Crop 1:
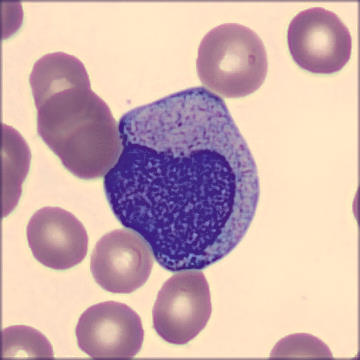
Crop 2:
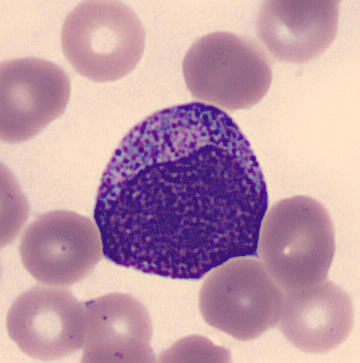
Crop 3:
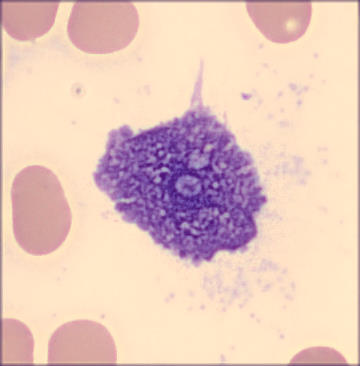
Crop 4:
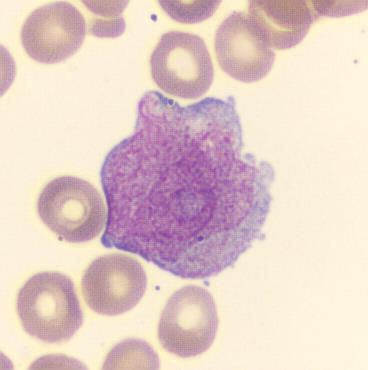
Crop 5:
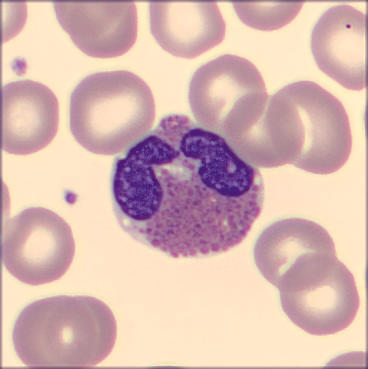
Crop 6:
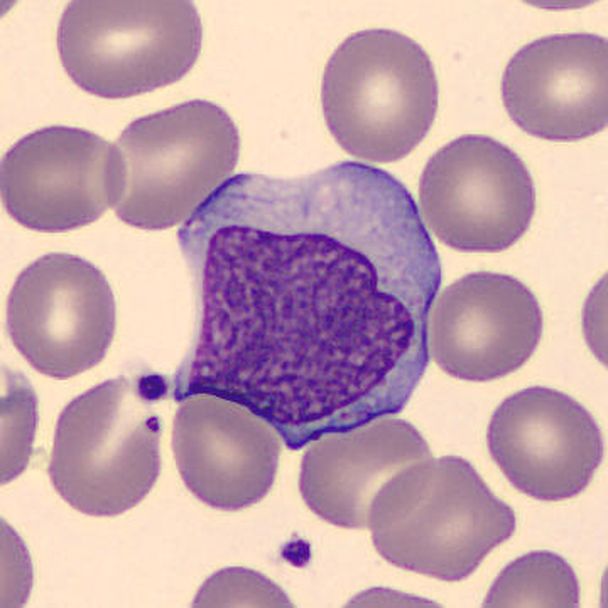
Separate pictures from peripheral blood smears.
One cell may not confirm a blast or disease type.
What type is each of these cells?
Crop 1: acute promyelocytic leukemia (AML-M3) cell
Crop 2: promyelocyte
Crop 3: lysed cell
Crop 4: acute promyelocytic leukemia (AML-M3) cell
Crop 5: eosinophil
Crop 6: hyperbasophilic/activated lymphocyte